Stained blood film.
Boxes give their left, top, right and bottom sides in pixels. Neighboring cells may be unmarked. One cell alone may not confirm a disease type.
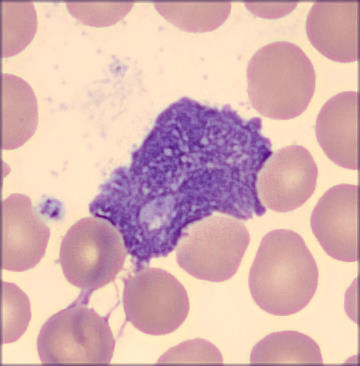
Lysed cell: left=90, top=97, right=270, bottom=261